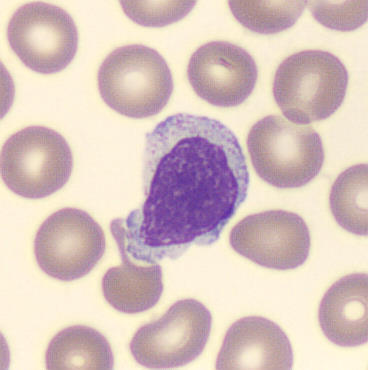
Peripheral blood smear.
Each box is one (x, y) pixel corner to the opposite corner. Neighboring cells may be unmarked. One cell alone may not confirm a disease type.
(109, 110) to (252, 265): large granular lymphocyte